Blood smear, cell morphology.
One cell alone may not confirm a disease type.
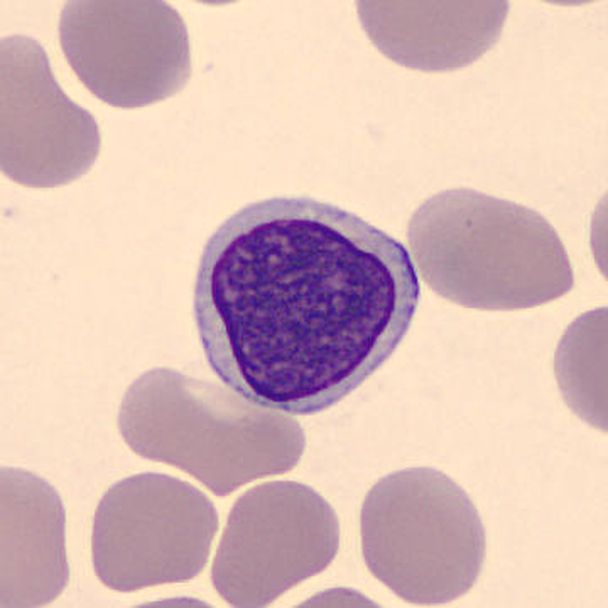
Cell type: marginal zone lymphoma cell.